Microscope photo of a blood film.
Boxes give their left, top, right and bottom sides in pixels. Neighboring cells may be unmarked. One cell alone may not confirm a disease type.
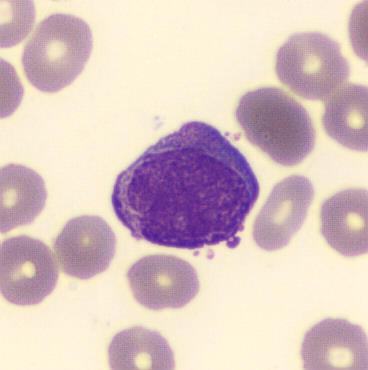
left=109, top=119, right=261, bottom=252: acute promyelocytic leukemia (AML-M3) cell